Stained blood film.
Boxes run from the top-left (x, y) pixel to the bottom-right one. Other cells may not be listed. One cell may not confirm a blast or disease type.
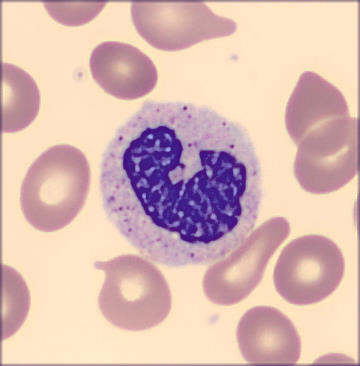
(96, 99) to (263, 268): neutrophil